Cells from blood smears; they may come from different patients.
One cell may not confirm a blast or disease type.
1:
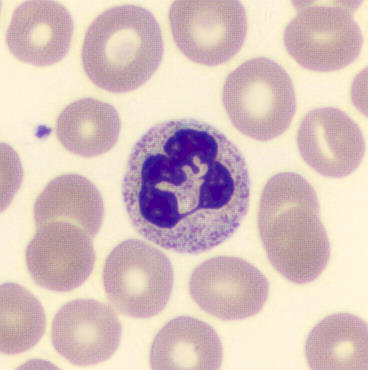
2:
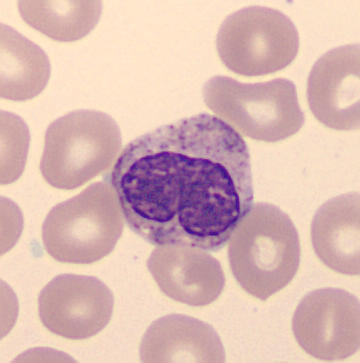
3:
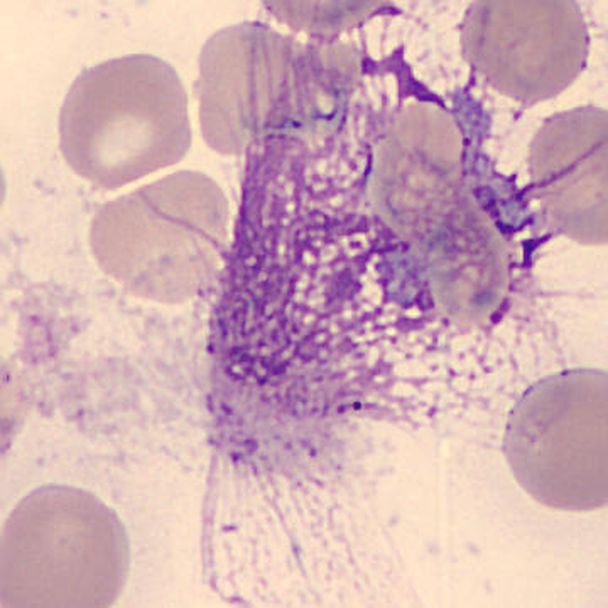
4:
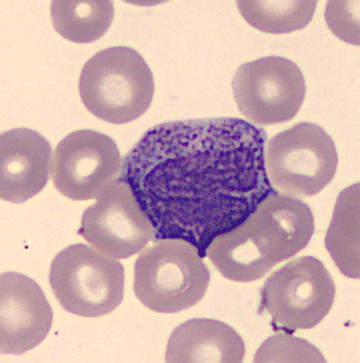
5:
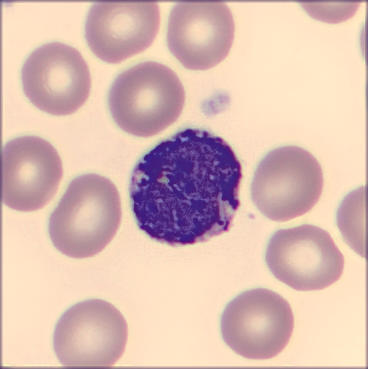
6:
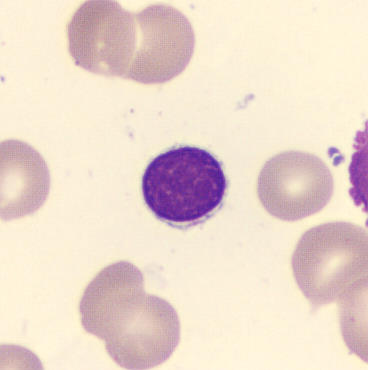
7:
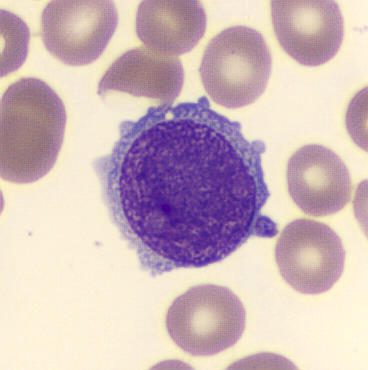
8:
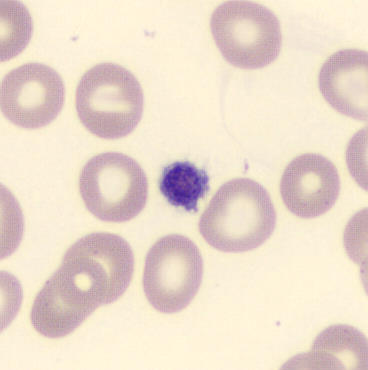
1: neutrophil
2: metamyelocyte
3: lysed cell
4: metamyelocyte
5: basophil
6: follicular lymphoma cell
7: monoblast
8: giant platelet